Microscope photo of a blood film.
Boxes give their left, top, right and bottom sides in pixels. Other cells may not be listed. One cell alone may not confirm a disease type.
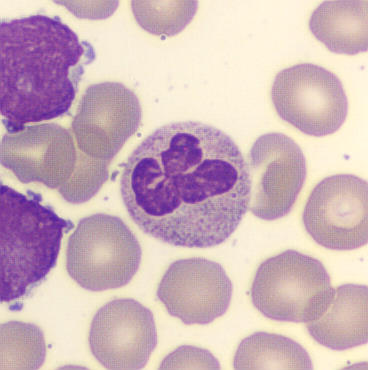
left=121, top=117, right=253, bottom=251: neutrophil